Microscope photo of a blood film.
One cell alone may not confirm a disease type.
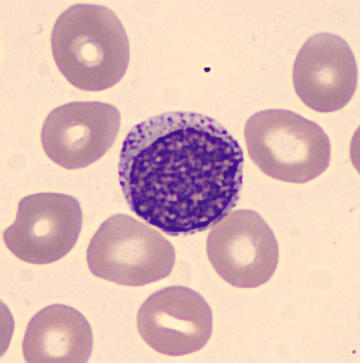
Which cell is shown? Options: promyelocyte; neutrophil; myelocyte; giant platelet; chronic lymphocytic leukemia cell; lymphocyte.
This is a myelocyte.